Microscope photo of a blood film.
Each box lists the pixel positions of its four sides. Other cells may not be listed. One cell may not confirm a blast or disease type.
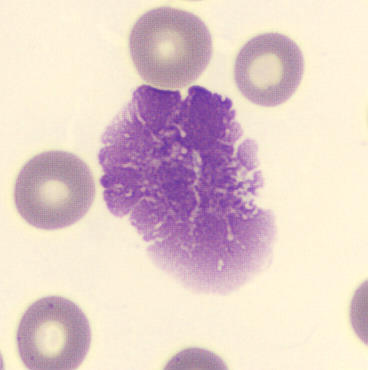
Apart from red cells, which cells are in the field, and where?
Lysed cell: left=95, top=70, right=277, bottom=295